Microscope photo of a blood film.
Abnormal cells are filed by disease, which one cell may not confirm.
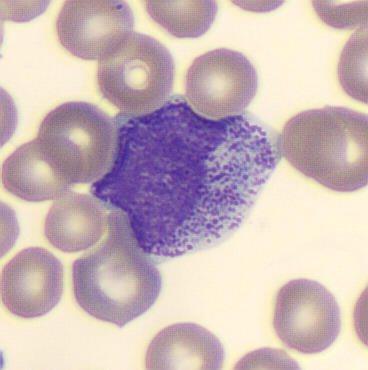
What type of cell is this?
Promyelocyte.